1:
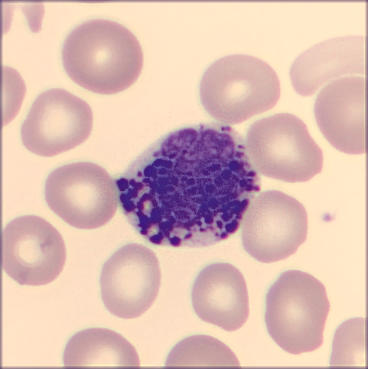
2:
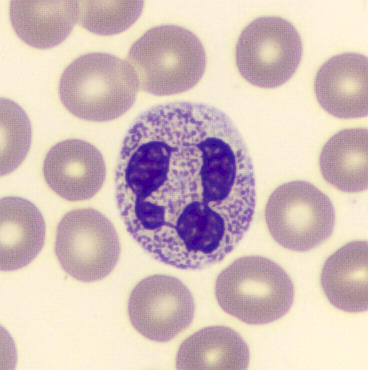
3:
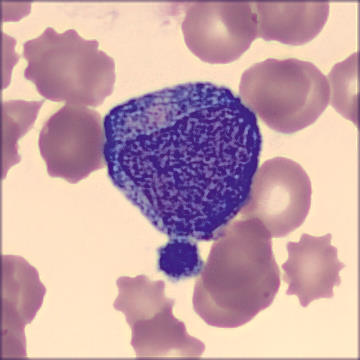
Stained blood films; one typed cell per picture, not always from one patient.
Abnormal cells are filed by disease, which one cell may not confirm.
1: basophil
2: neutrophil
3: promyelocyte